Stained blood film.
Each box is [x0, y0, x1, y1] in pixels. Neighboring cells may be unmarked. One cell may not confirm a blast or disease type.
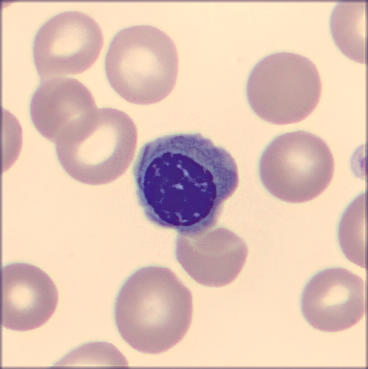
Erythroblast: [133, 130, 238, 235]